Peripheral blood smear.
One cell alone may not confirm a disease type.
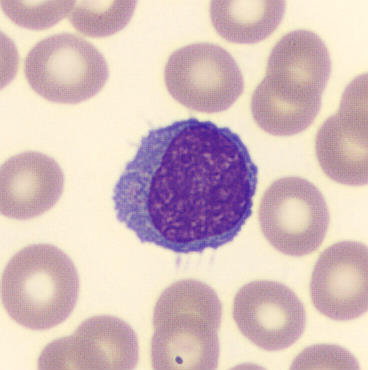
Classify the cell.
Hyperbasophilic/activated lymphocyte.